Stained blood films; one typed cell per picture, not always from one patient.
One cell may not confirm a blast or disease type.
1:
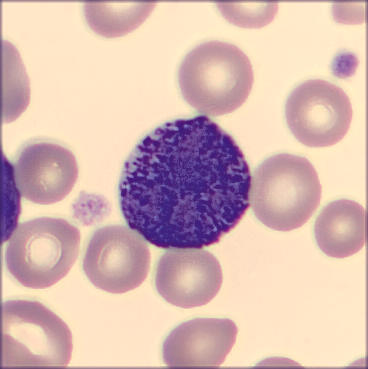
Basophil.
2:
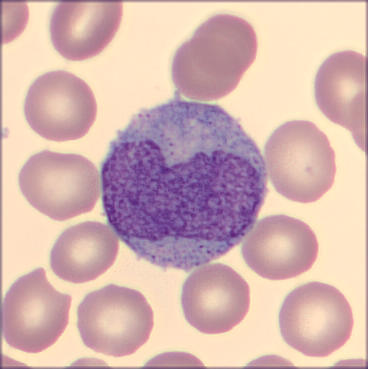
Monocyte.
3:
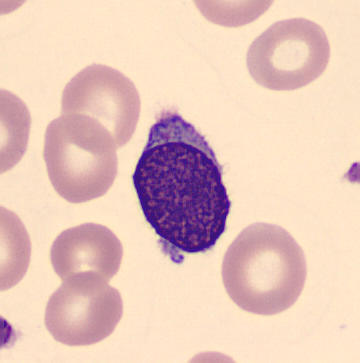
Marginal zone lymphoma cell.